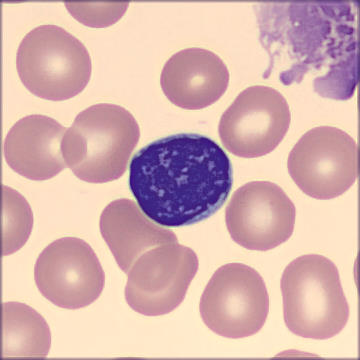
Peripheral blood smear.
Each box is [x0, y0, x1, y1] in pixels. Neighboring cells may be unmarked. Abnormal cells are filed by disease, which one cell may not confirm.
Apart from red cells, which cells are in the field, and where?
Chronic lymphocytic leukemia cell: [127, 130, 234, 227]